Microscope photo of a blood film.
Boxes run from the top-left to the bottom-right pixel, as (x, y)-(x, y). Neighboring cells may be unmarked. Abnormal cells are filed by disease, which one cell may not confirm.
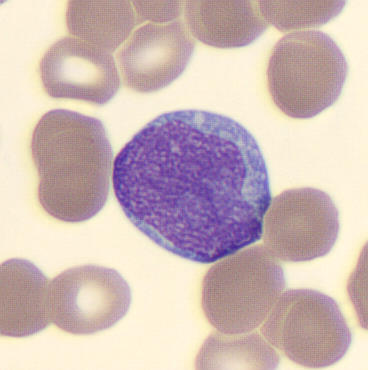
(110, 104)-(274, 266): undifferentiated blast